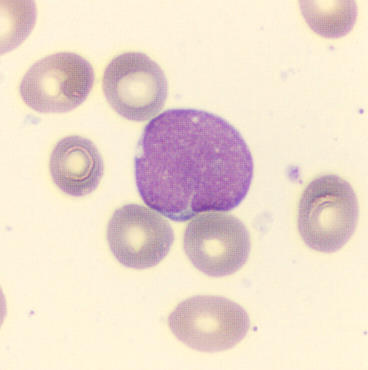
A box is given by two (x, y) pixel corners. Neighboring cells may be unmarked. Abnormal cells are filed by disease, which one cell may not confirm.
Microscope photo of a blood film.
Lymphoblast: (131, 104)-(256, 224)